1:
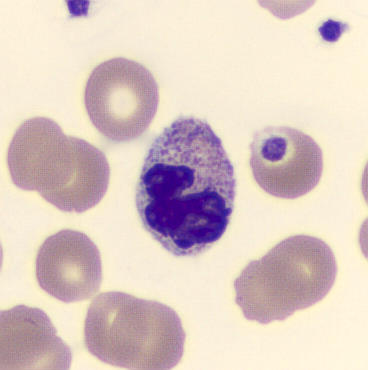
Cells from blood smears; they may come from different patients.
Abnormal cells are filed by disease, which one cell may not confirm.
Neutrophil.
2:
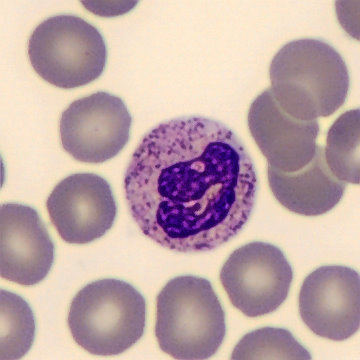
Neutrophil.
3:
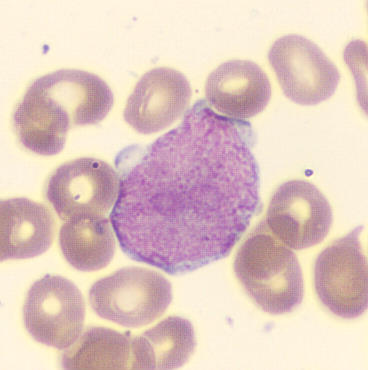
Acute promyelocytic leukemia (AML-M3) cell.
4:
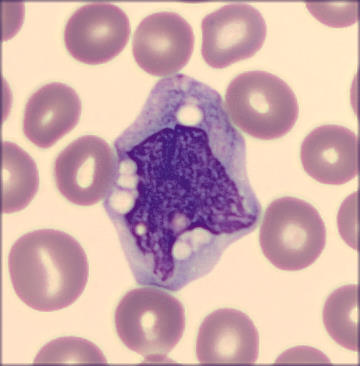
Monocyte.